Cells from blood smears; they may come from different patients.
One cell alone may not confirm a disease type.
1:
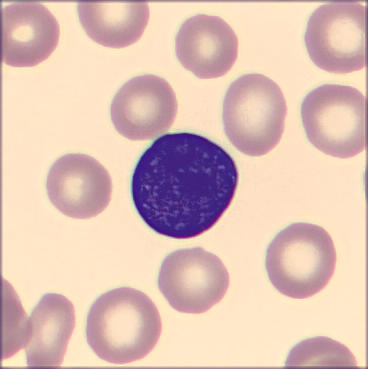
Lymphoblast.
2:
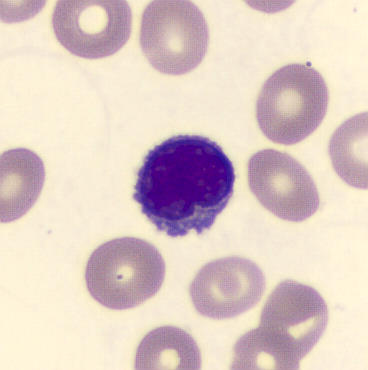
Lymphocyte.